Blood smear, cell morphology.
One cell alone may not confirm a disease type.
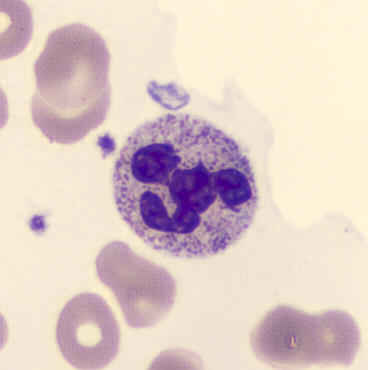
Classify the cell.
This is a neutrophil.